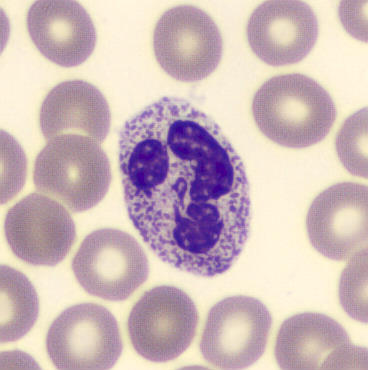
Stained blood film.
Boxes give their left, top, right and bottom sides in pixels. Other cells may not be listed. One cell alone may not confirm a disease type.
Neutrophil: left=114, top=95, right=256, bottom=278